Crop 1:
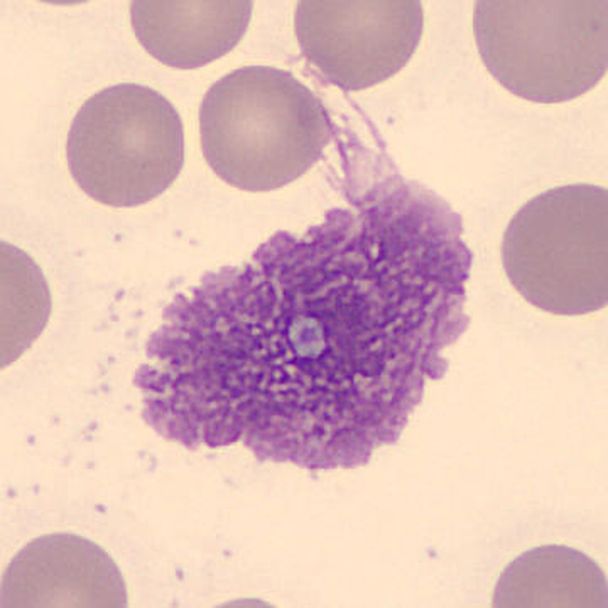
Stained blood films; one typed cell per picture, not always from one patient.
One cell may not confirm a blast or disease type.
Lysed cell.
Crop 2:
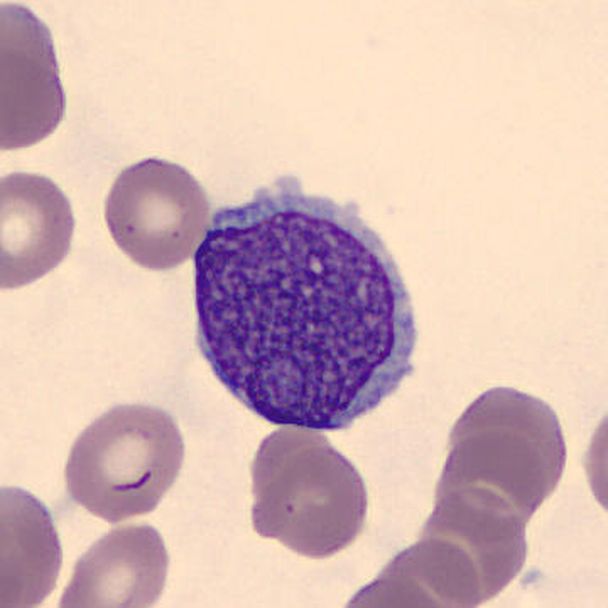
Myeloblast.
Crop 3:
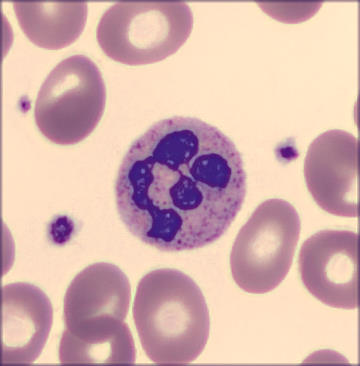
Neutrophil.
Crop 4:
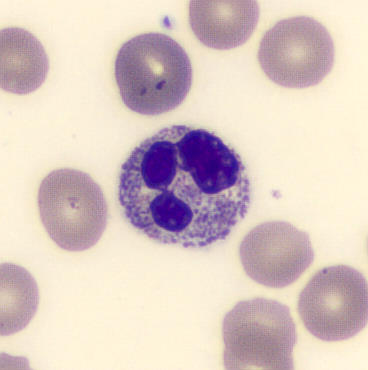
Neutrophil.
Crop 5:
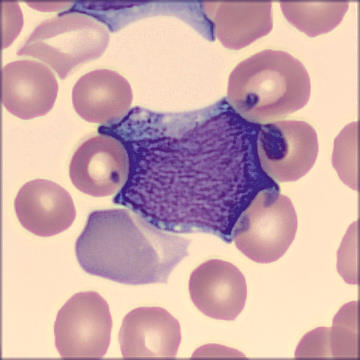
Lymphoblast.
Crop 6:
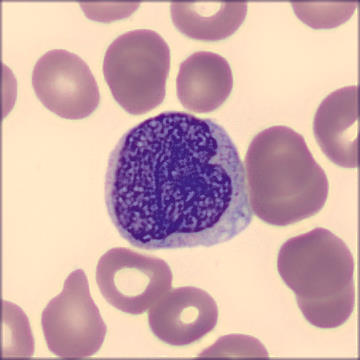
Acute promyelocytic leukemia (AML-M3) cell.
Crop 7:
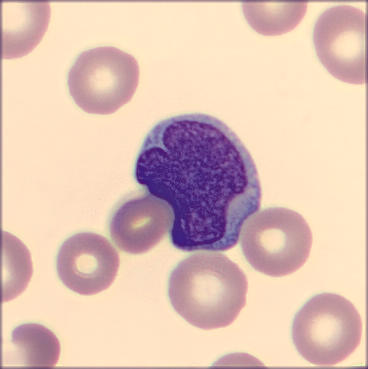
Undifferentiated blast.
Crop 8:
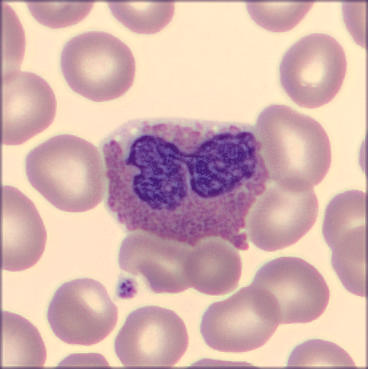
Eosinophil.